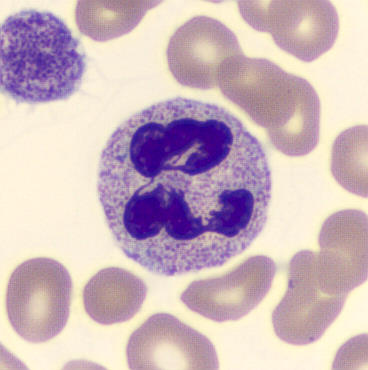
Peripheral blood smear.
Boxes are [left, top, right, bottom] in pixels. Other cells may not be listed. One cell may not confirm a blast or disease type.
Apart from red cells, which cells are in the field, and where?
Giant platelet: [1, 5, 86, 106]
Neutrophil: [93, 94, 275, 279]